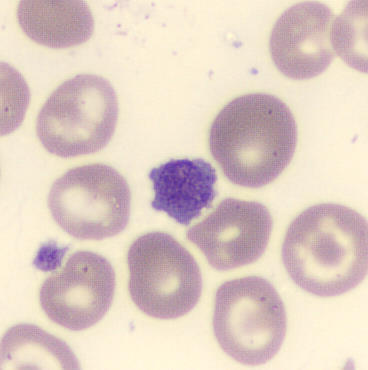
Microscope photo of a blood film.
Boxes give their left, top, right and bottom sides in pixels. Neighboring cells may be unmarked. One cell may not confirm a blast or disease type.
left=145, top=155, right=217, bottom=224: giant platelet